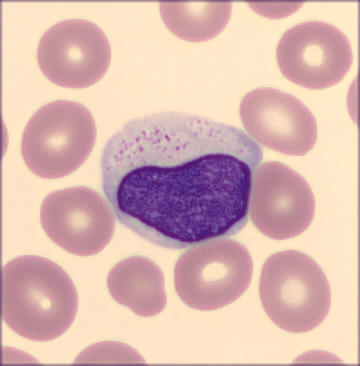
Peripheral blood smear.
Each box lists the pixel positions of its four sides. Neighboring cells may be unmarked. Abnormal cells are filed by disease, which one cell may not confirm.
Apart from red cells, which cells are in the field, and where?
Large granular lymphocyte: left=99, top=106, right=262, bottom=250